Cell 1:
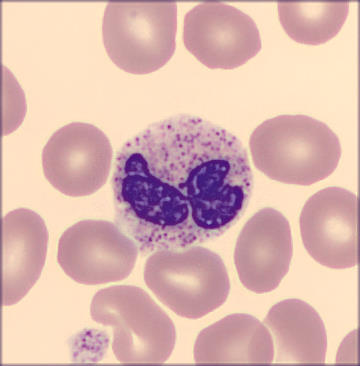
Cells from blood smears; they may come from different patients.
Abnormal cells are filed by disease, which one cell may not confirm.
Neutrophil.
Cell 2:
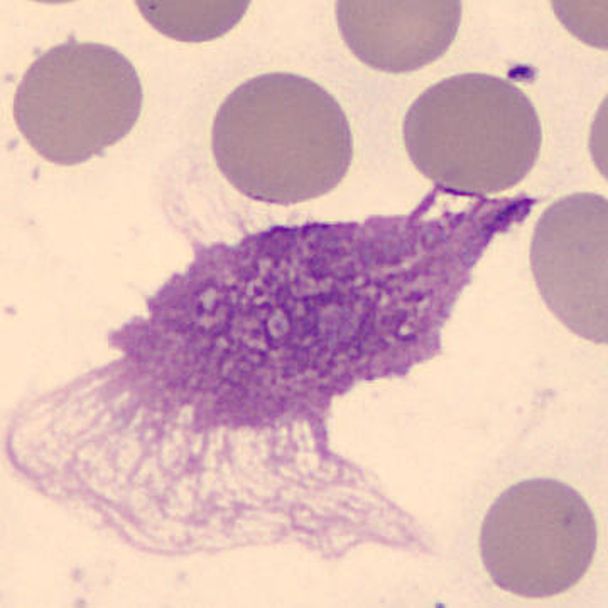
Lysed cell.
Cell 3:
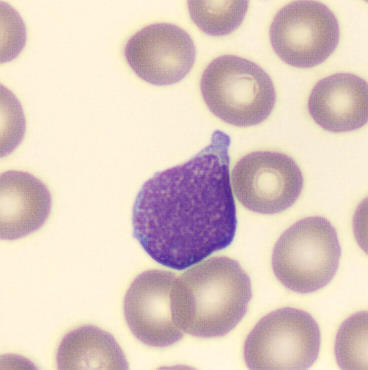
Lymphoblast.